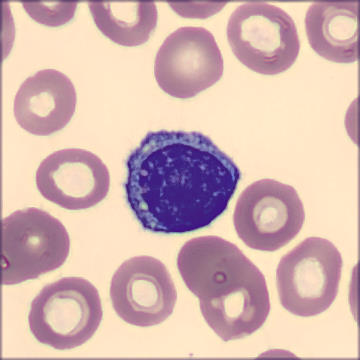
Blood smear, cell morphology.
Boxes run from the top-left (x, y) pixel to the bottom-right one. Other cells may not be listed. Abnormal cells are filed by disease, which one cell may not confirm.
(123, 127) to (240, 235): lymphocyte